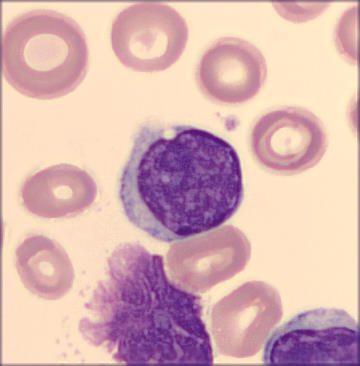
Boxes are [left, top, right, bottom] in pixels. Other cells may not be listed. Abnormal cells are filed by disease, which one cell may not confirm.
Microscope photo of a blood film.
Lysed cell: [47, 231, 232, 361]
Chronic lymphocytic leukemia cell: [118, 120, 245, 243]